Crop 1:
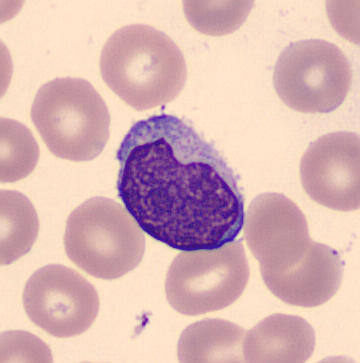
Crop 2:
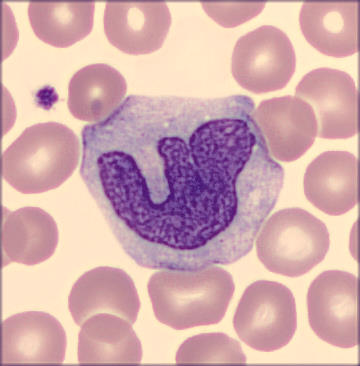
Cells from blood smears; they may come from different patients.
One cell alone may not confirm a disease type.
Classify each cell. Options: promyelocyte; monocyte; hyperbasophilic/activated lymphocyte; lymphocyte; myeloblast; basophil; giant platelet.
Crop 1: hyperbasophilic/activated lymphocyte
Crop 2: monocyte